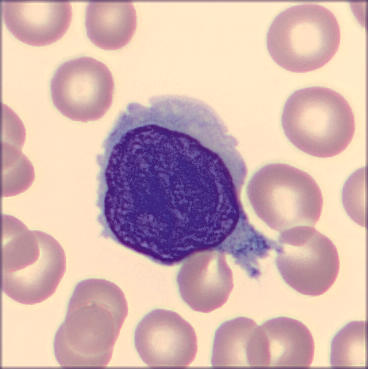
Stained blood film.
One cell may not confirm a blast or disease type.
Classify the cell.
The cell is a Sézary cell.